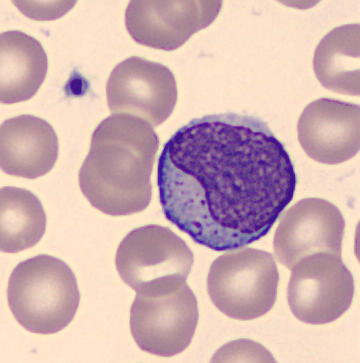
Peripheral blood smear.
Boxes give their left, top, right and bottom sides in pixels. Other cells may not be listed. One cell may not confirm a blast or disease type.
Hyperbasophilic/activated lymphocyte: left=155, top=110, right=296, bottom=254